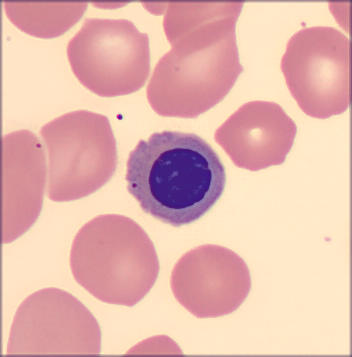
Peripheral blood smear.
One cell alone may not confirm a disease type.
The cell is an erythroblast.